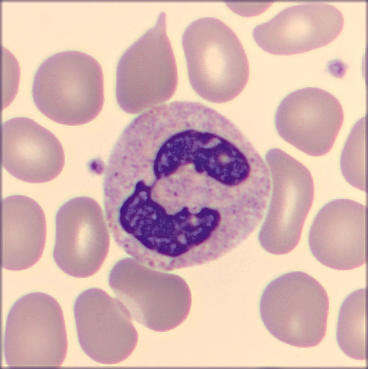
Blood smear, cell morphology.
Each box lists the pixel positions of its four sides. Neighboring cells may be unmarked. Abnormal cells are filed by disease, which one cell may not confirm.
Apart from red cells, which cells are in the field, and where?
Neutrophil: left=101, top=100, right=271, bottom=273